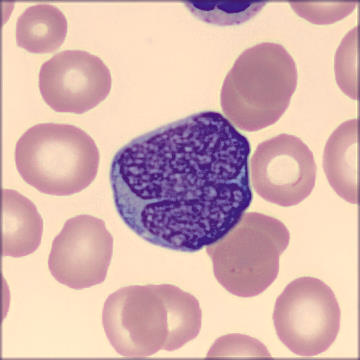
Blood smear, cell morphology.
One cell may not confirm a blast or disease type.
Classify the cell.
The cell is an undifferentiated blast.